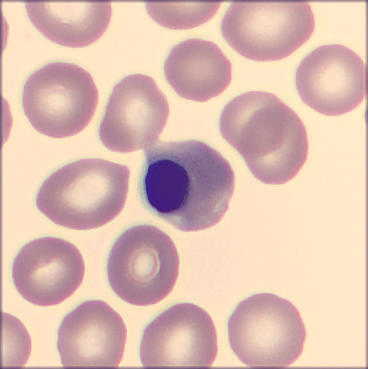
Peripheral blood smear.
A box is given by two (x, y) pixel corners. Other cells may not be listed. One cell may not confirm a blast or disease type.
Erythroblast: (140, 138)-(235, 231)